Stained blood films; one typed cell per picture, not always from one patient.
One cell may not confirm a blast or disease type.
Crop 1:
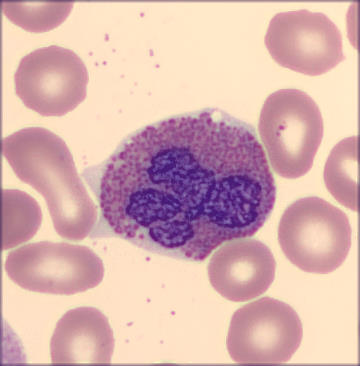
Eosinophil.
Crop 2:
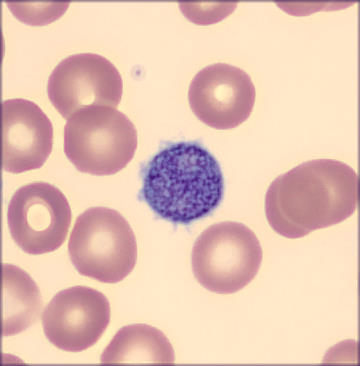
Giant platelet.
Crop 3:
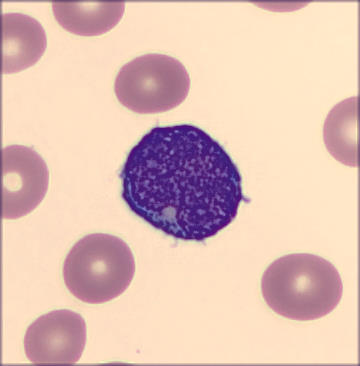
Lymphoblast.